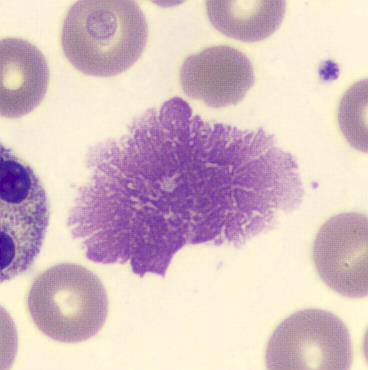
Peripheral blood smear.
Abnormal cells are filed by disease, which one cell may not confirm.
Lysed cell.